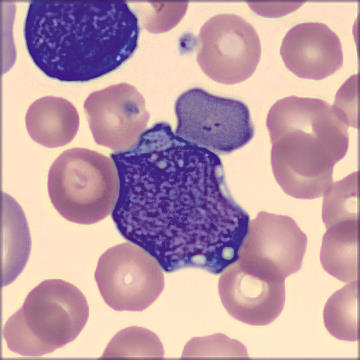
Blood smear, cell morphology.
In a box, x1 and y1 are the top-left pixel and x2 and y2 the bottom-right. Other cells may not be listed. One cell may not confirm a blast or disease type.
x1=19 y1=0 x2=126 y2=99: lymphocyte
x1=106 y1=121 x2=247 y2=275: lymphoblast